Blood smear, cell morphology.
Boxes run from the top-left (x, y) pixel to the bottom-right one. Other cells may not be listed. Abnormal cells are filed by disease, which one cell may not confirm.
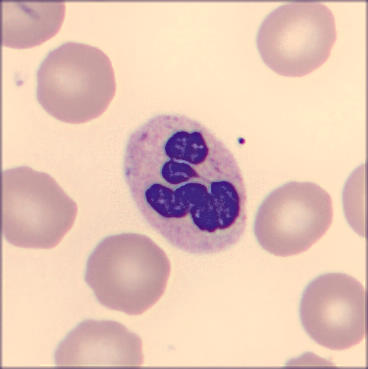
Neutrophil: (123, 111) to (247, 255)